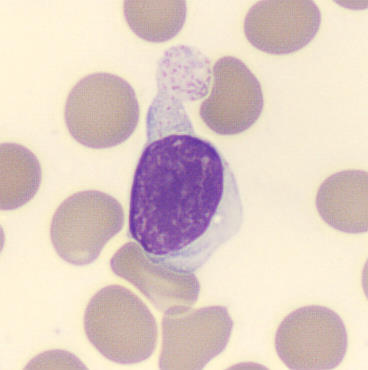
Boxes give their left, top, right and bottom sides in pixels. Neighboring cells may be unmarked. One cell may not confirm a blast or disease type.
Blood smear, cell morphology.
Large granular lymphocyte: left=123, top=128, right=242, bottom=275